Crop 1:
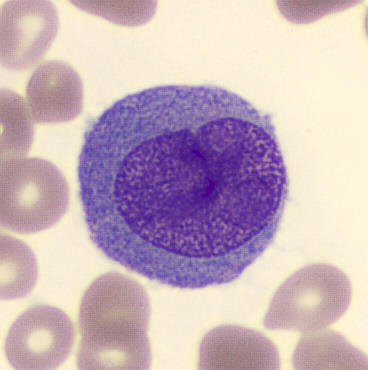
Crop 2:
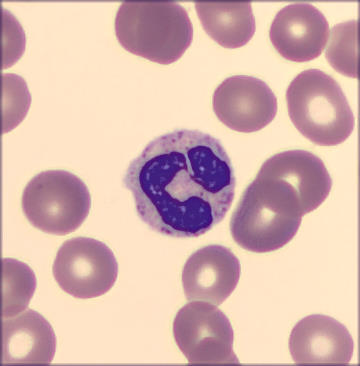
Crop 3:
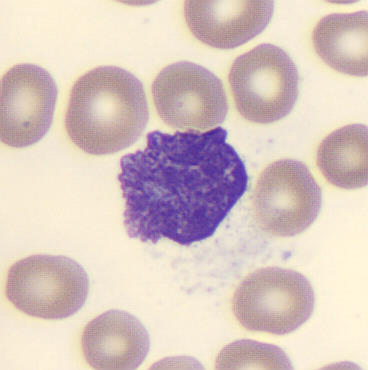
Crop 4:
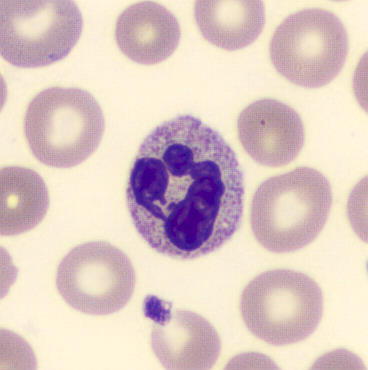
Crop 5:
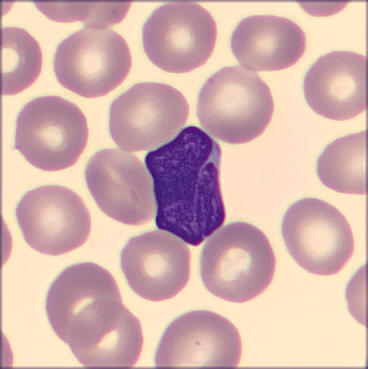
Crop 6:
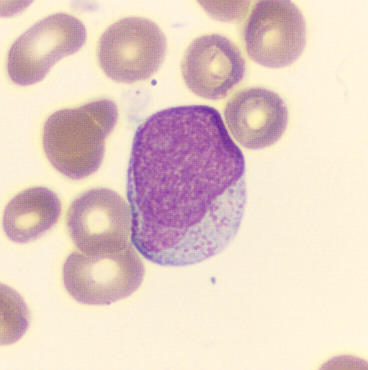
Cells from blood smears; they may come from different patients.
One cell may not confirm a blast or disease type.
Crop 1: monoblast
Crop 2: neutrophil
Crop 3: lysed cell
Crop 4: neutrophil
Crop 5: follicular lymphoma cell
Crop 6: acute promyelocytic leukemia (AML-M3) cell